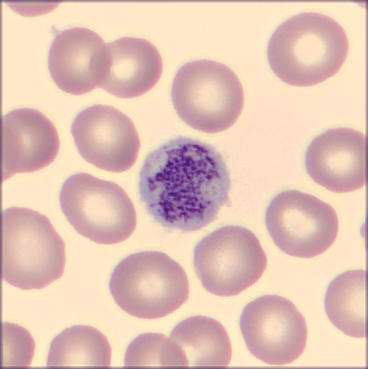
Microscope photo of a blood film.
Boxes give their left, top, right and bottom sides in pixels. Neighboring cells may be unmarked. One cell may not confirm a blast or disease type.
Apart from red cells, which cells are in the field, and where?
Giant platelet: left=137, top=134, right=230, bottom=233